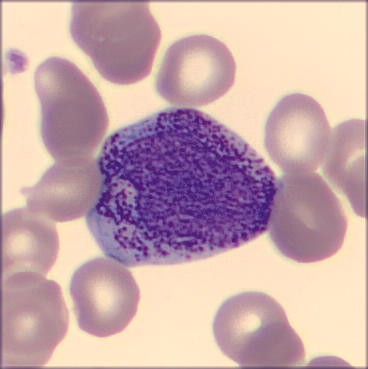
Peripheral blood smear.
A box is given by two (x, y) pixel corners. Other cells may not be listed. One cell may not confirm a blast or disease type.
Promyelocyte: (85, 106)-(274, 268)